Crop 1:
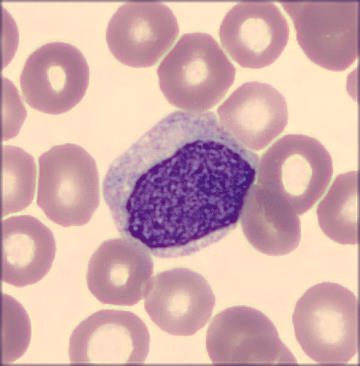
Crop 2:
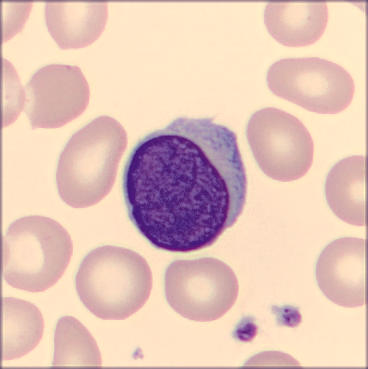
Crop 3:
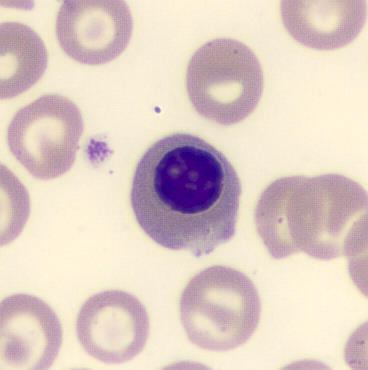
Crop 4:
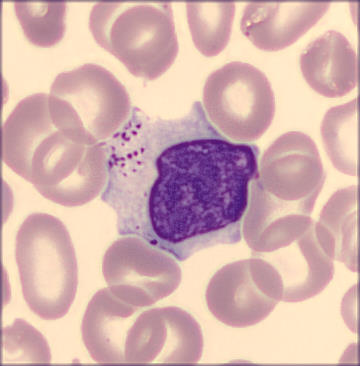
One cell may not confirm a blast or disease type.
Separate pictures from peripheral blood smears.
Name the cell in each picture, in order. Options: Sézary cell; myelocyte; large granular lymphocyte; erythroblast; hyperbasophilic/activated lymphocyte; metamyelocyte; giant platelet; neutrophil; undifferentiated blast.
Crop 1: myelocyte
Crop 2: Sézary cell
Crop 3: erythroblast
Crop 4: large granular lymphocyte